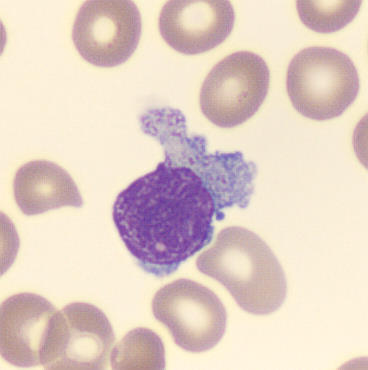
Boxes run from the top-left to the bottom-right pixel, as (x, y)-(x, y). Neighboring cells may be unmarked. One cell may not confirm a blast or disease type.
Microscope photo of a blood film.
(110, 106)-(257, 281): large granular lymphocyte